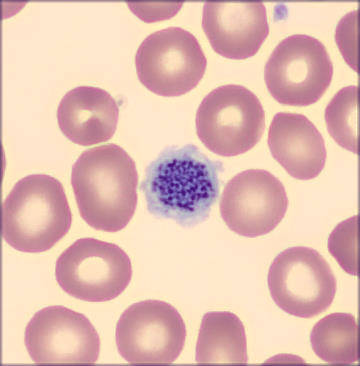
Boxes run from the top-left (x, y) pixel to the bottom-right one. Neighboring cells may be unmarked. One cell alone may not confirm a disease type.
Stained blood film.
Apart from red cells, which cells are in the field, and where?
Giant platelet: (139, 141) to (222, 228)